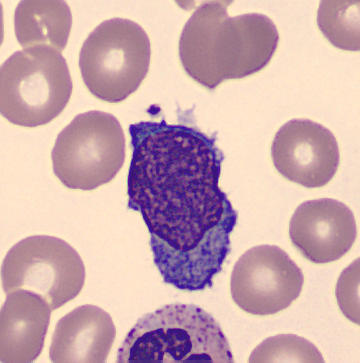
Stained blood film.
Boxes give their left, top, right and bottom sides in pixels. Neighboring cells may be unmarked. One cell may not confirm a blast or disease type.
Hyperbasophilic/activated lymphocyte: left=124, top=103, right=238, bottom=293